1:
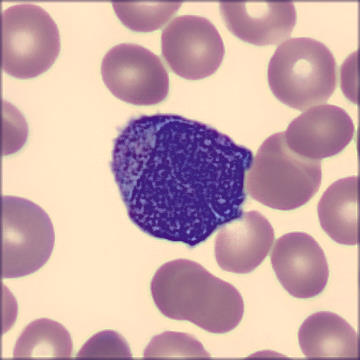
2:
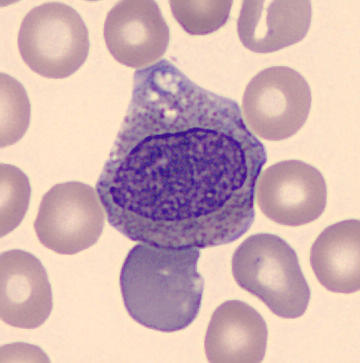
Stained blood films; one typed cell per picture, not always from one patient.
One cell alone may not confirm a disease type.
1: acute promyelocytic leukemia (AML-M3) cell
2: myelocyte